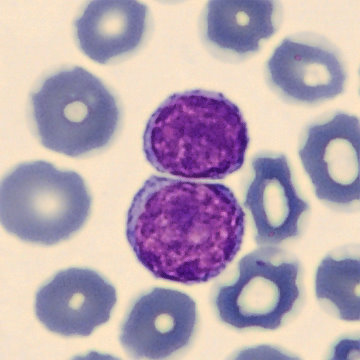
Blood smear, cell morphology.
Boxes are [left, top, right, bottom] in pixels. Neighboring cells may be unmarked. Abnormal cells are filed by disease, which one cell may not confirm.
Chronic lymphocytic leukemia cell: [124, 174, 246, 284]
Chronic lymphocytic leukemia cell: [142, 85, 251, 181]